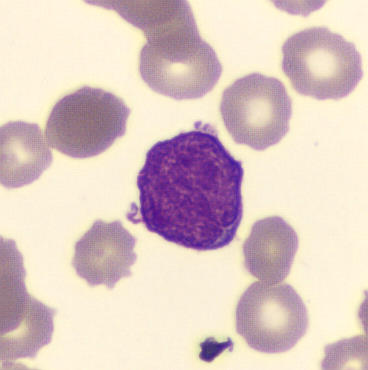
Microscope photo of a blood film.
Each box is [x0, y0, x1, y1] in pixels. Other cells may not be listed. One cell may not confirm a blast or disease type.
Acute promyelocytic leukemia (AML-M3) cell: [133, 121, 246, 253]